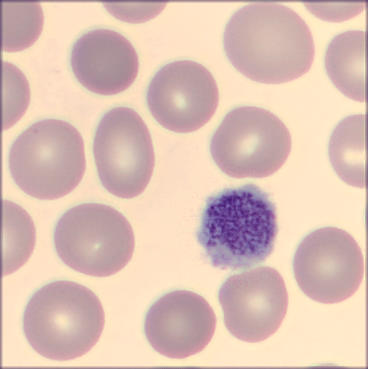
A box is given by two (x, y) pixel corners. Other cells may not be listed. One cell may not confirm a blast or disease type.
Stained blood film.
Giant platelet: (194, 184)-(281, 271)